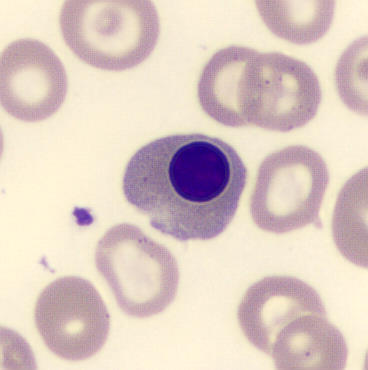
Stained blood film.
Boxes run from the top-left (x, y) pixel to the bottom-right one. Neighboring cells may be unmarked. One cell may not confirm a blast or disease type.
Erythroblast: (122, 131) to (248, 242)